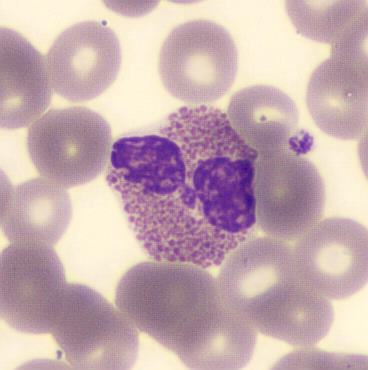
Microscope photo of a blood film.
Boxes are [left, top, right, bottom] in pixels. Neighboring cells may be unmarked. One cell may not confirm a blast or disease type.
Eosinophil: [104, 104, 259, 269]